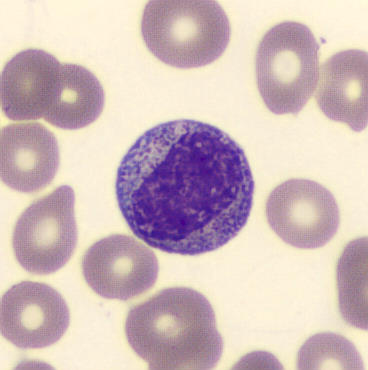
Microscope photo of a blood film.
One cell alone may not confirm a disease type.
The cell is a myelocyte.